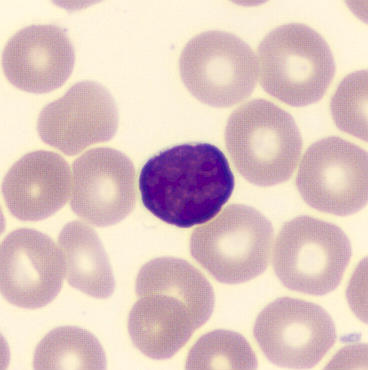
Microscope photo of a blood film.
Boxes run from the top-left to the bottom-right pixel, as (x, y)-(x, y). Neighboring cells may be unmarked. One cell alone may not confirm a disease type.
(136, 139)-(236, 228): follicular lymphoma cell